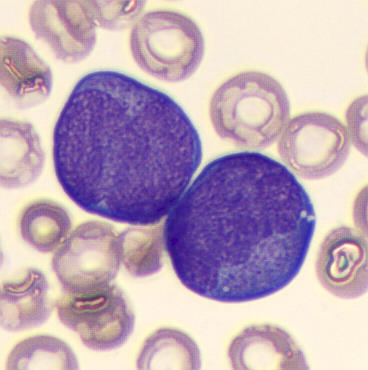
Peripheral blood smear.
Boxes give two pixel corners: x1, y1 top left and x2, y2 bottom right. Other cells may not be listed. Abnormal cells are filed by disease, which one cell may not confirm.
x1=47 y1=64 x2=203 y2=251: acute promyelocytic leukemia (AML-M3) cell
x1=158 y1=151 x2=319 y2=306: acute promyelocytic leukemia (AML-M3) cell